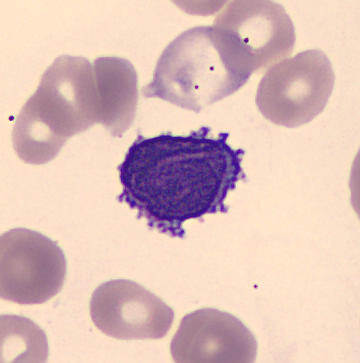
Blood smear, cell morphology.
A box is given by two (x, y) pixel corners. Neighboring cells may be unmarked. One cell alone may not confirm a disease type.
(116, 130)-(245, 238): acute promyelocytic leukemia (AML-M3) cell